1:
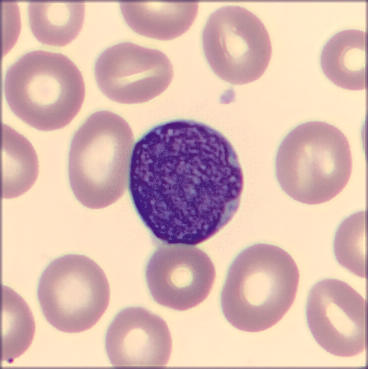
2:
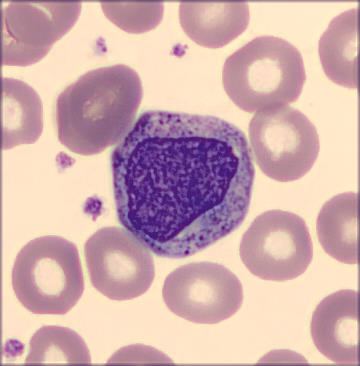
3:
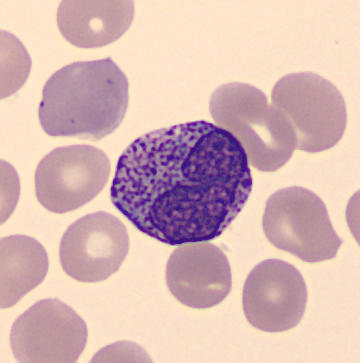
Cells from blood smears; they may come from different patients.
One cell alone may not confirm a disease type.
1: lymphoblast
2: myelocyte
3: metamyelocyte